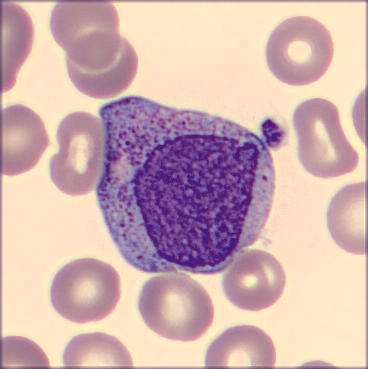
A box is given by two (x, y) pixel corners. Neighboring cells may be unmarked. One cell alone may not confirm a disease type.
Peripheral blood smear.
Myelocyte: (90, 95)-(276, 276)